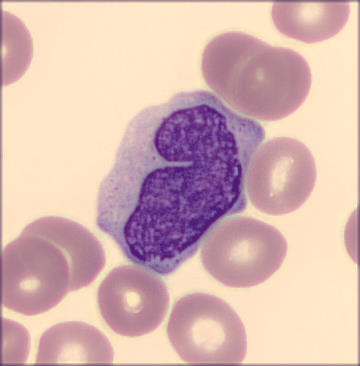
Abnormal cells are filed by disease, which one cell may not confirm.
Peripheral blood smear.
Monocyte.